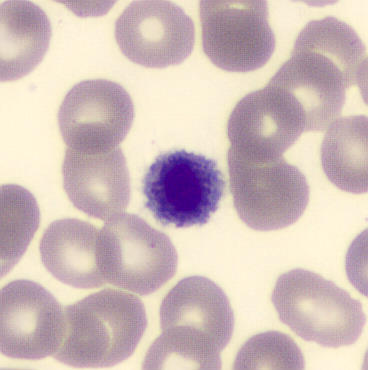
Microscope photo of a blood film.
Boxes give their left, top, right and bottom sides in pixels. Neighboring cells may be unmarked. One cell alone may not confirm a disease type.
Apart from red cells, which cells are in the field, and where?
Giant platelet: left=139, top=147, right=227, bottom=229